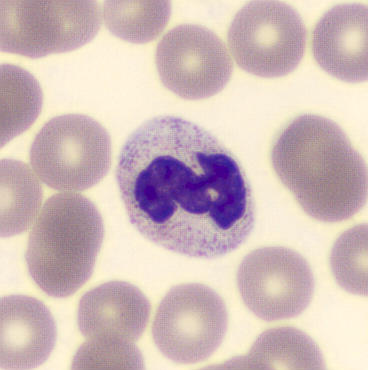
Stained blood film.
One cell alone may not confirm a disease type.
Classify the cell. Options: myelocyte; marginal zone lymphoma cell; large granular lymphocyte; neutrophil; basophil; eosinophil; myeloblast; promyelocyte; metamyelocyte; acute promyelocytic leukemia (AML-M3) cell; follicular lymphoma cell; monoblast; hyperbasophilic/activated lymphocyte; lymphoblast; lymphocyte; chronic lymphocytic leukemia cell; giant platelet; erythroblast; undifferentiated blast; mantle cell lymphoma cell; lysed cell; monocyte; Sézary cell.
The cell is a neutrophil.